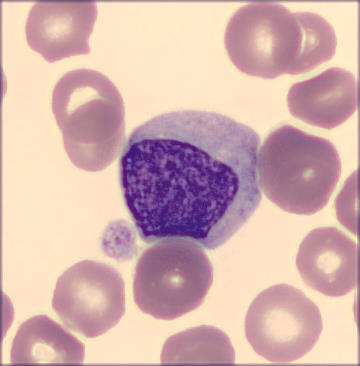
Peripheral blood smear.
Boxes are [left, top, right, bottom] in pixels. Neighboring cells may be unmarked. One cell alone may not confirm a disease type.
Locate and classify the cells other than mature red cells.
Myelocyte: [116, 106, 261, 251]